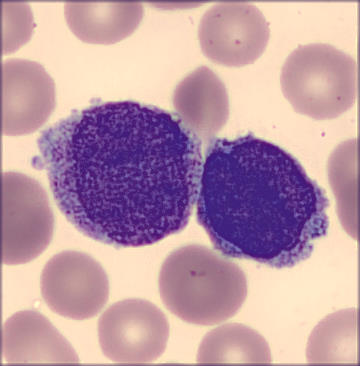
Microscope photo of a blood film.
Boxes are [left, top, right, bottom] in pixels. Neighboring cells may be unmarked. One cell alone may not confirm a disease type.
[38, 97, 201, 248]: acute promyelocytic leukemia (AML-M3) cell
[195, 132, 329, 269]: acute promyelocytic leukemia (AML-M3) cell